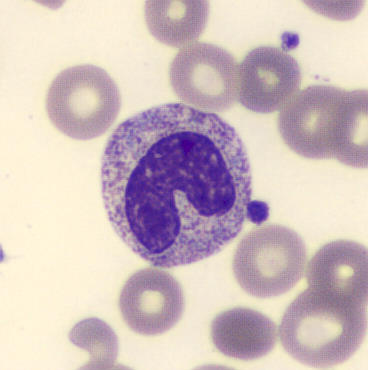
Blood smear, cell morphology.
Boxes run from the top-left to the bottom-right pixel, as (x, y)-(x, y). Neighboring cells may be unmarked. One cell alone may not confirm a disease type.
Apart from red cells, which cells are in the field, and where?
Metamyelocyte: (96, 100)-(256, 269)